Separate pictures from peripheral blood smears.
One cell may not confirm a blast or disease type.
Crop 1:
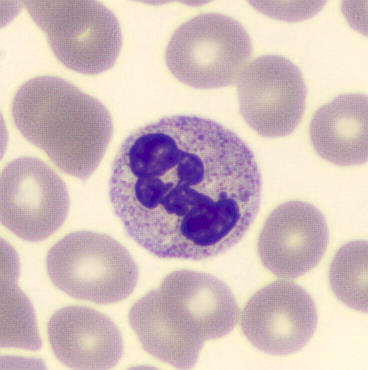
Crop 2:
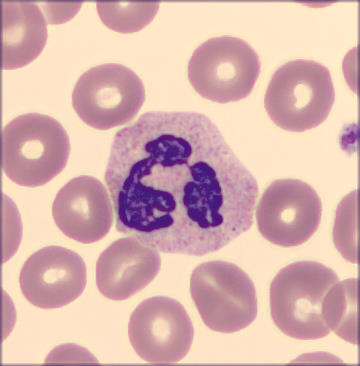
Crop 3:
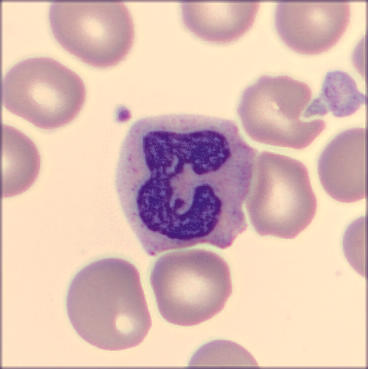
Crop 1: neutrophil
Crop 2: neutrophil
Crop 3: neutrophil